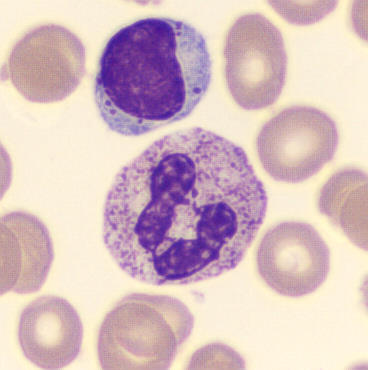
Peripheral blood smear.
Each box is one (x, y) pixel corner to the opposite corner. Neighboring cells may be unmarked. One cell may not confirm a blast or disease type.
Neutrophil: (97, 122) to (269, 292)